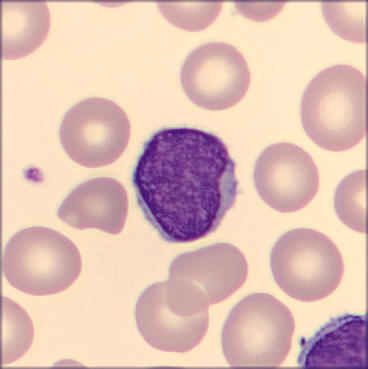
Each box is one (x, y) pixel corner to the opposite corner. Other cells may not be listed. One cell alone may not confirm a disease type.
Microscope photo of a blood film.
(130, 123) to (239, 244): marginal zone lymphoma cell